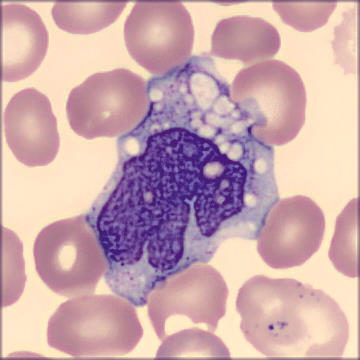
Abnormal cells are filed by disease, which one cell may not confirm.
Stained blood film.
The cell is a monocyte.